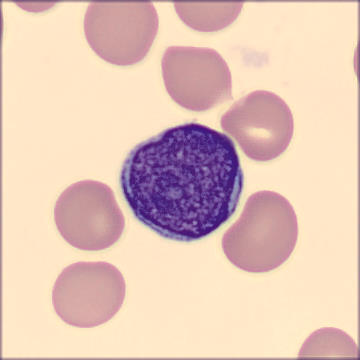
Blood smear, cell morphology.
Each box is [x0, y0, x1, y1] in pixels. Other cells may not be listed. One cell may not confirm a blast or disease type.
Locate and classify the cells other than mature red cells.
Undifferentiated blast: [120, 120, 245, 244]